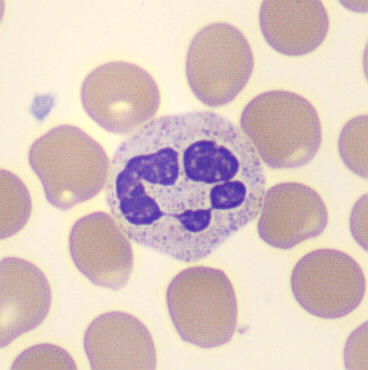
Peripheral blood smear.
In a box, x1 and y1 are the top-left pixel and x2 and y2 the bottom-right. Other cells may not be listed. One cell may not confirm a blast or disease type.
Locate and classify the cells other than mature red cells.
Neutrophil: x1=107 y1=108 x2=268 y2=264